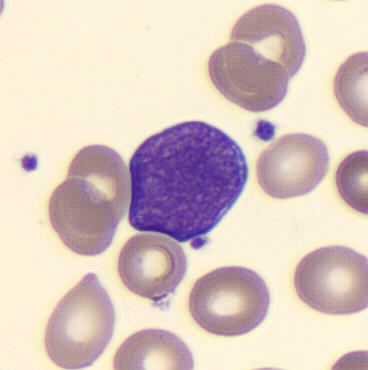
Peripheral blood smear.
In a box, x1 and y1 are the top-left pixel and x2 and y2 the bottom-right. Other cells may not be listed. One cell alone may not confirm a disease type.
x1=123 y1=117 x2=250 y2=248: lymphoblast